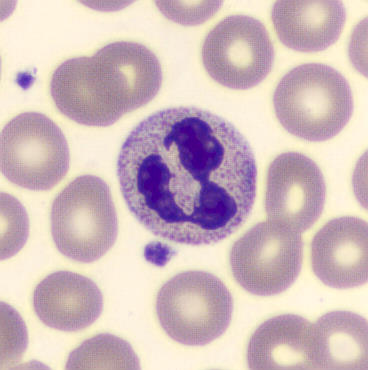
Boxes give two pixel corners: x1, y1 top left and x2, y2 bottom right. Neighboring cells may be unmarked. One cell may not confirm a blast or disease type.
Stained blood film.
Neutrophil: x1=115 y1=102 x2=259 y2=248